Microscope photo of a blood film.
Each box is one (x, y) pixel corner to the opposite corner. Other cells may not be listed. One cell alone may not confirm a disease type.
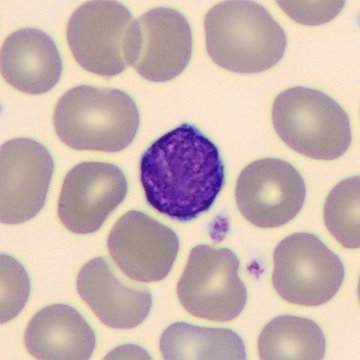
Lymphocyte: (137, 119) to (228, 221)